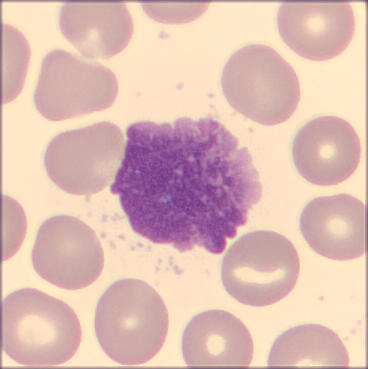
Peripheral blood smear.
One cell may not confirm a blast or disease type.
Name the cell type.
The cell is a lysed cell.